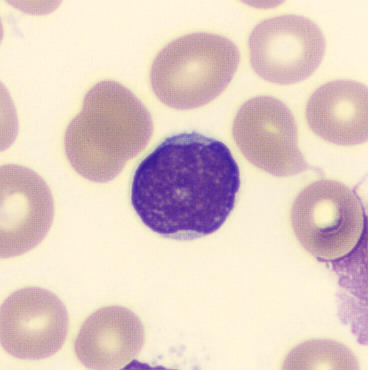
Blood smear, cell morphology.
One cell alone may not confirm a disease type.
Mantle cell lymphoma cell.